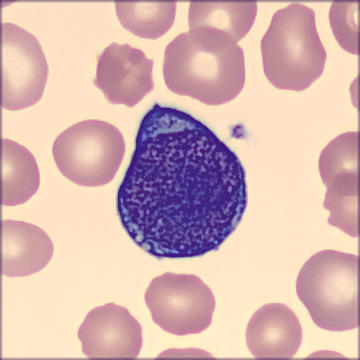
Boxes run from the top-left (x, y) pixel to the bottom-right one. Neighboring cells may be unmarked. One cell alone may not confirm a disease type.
Blood smear, cell morphology.
Lymphoblast: (114, 104) to (251, 260)